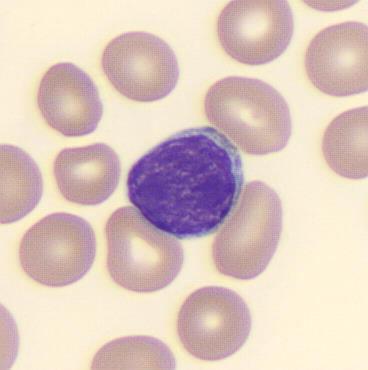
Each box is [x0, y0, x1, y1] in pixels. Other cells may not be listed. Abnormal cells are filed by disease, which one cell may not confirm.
Peripheral blood smear.
Chronic lymphocytic leukemia cell: [125, 124, 246, 240]